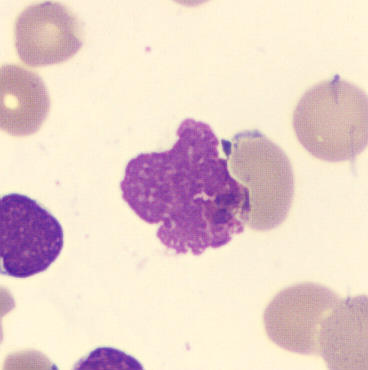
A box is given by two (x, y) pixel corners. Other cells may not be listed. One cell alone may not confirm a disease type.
Microscope photo of a blood film.
Lysed cell: (119, 119)-(249, 260)